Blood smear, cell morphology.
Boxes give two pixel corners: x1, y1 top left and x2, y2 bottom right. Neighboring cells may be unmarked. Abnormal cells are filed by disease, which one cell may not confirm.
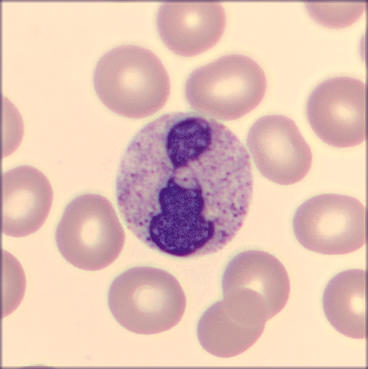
Neutrophil: x1=113 y1=112 x2=253 y2=261